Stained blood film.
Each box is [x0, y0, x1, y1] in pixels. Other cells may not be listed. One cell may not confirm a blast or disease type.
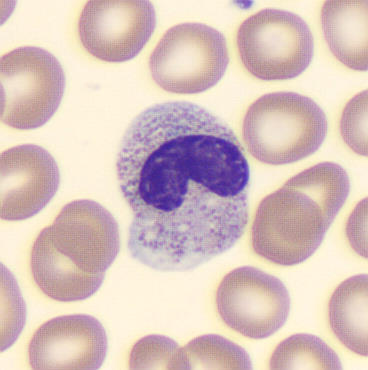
[112, 100, 255, 274]: metamyelocyte